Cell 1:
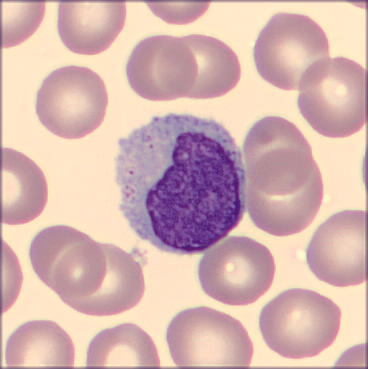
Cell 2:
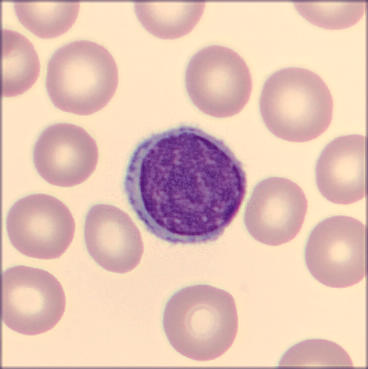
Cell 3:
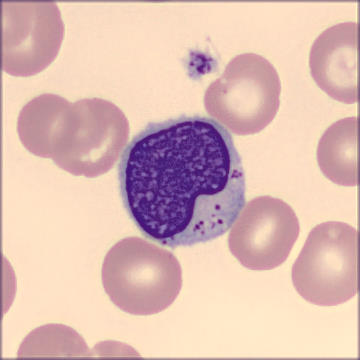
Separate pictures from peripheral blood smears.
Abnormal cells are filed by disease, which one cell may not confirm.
Cell 1: large granular lymphocyte
Cell 2: marginal zone lymphoma cell
Cell 3: large granular lymphocyte